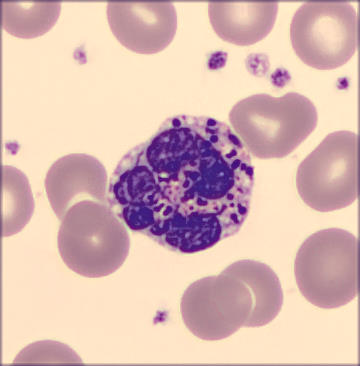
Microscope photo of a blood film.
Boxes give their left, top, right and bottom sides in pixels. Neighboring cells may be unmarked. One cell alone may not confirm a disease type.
Basophil: left=109, top=111, right=255, bottom=257